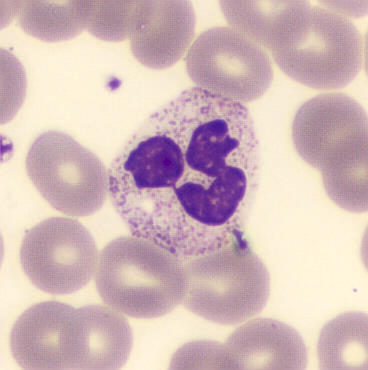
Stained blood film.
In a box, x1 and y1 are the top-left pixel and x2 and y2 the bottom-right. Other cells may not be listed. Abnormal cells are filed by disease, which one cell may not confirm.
Neutrophil: x1=107 y1=86 x2=262 y2=261